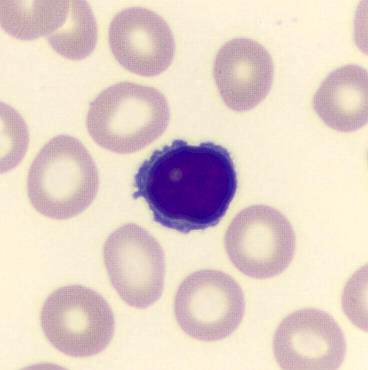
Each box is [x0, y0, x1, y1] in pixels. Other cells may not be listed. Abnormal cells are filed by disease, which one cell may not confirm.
Blood smear, cell morphology.
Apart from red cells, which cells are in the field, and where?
Lymphocyte: [131, 134, 241, 233]